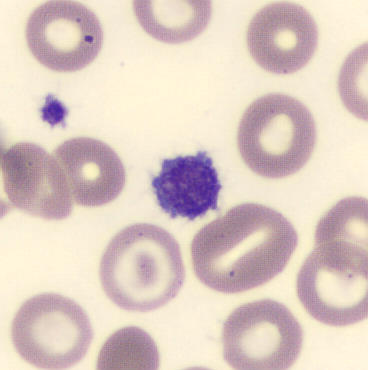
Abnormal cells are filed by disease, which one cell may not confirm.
Blood smear, cell morphology.
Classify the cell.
Giant platelet.